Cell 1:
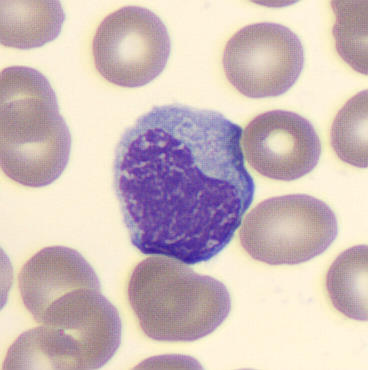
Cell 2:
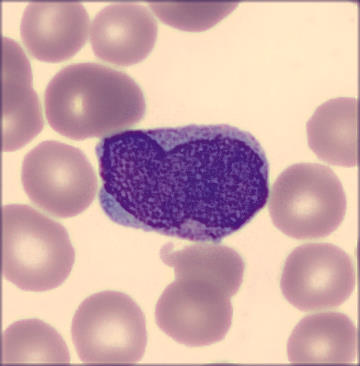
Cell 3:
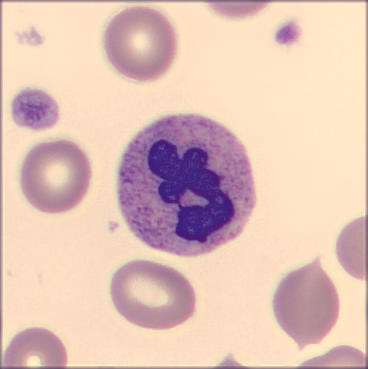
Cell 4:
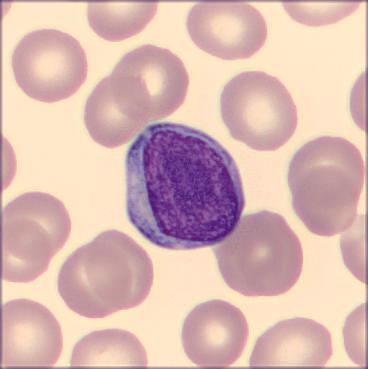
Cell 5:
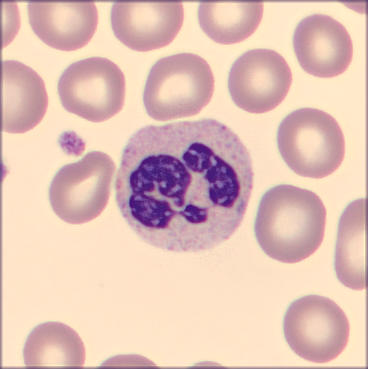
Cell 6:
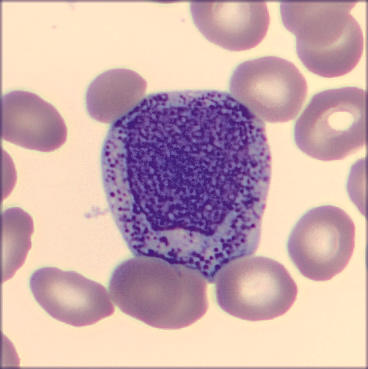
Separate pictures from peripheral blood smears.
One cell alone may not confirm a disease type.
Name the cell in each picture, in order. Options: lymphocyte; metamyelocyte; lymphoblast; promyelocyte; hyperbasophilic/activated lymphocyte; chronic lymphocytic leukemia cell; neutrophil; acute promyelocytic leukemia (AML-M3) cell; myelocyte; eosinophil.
Cell 1: hyperbasophilic/activated lymphocyte
Cell 2: acute promyelocytic leukemia (AML-M3) cell
Cell 3: neutrophil
Cell 4: lymphocyte
Cell 5: neutrophil
Cell 6: myelocyte